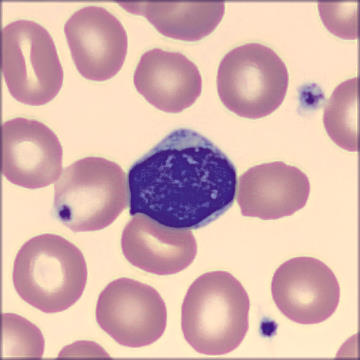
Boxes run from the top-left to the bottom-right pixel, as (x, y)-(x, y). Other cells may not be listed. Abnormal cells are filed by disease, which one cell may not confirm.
Microscope photo of a blood film.
Chronic lymphocytic leukemia cell: (126, 125)-(238, 233)